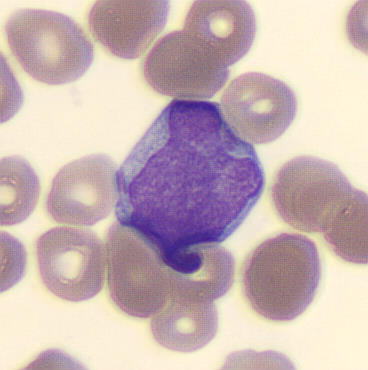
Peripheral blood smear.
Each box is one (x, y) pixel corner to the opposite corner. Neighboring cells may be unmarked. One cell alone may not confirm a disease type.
(111, 98) to (267, 270): myeloblast